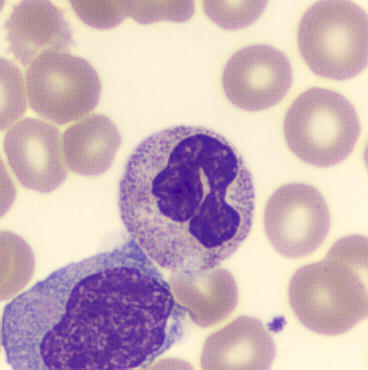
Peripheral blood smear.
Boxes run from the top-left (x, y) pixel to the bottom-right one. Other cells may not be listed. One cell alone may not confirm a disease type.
Monocyte: (6, 231) to (166, 363)
Neutrophil: (116, 121) to (258, 274)